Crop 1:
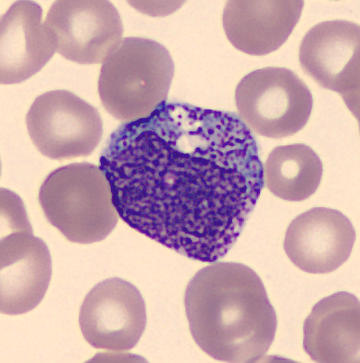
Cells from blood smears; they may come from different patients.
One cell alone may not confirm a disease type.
Promyelocyte.
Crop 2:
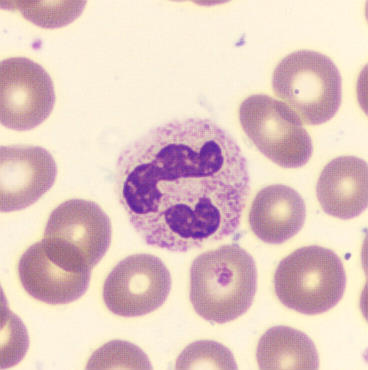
Neutrophil.
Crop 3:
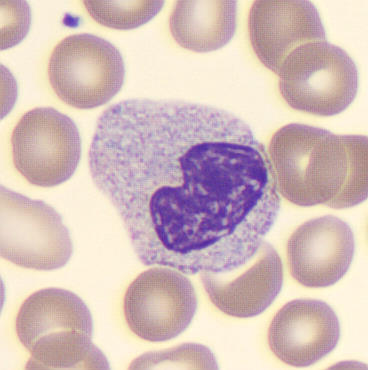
Metamyelocyte.
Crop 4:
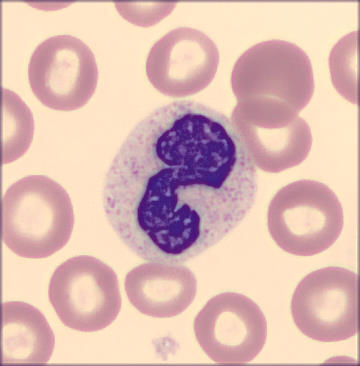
Neutrophil.